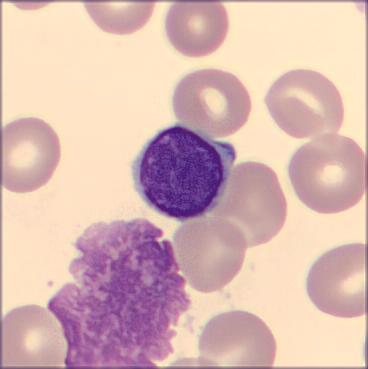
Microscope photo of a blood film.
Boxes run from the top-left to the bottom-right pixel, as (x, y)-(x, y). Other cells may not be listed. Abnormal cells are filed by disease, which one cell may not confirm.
Lysed cell: (40, 205)-(202, 369)
Chronic lymphocytic leukemia cell: (130, 122)-(233, 221)